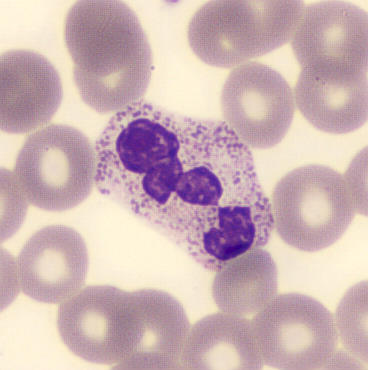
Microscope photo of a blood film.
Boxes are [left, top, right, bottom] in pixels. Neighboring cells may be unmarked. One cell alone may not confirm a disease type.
Neutrophil: [93, 98, 271, 275]